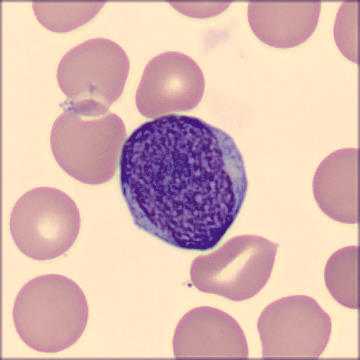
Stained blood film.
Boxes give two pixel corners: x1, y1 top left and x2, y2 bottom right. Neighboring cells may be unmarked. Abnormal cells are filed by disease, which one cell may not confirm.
Undifferentiated blast: x1=118 y1=112 x2=250 y2=254